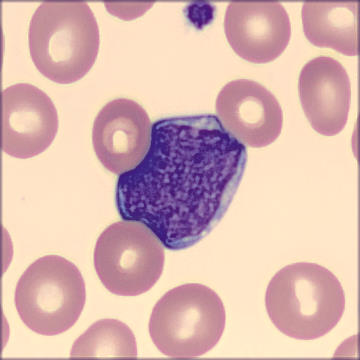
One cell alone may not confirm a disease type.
Microscope photo of a blood film.
Classified as an undifferentiated blast.